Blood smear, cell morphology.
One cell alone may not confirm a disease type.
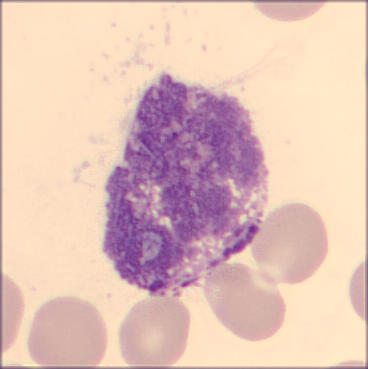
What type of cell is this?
The cell is a lysed cell.